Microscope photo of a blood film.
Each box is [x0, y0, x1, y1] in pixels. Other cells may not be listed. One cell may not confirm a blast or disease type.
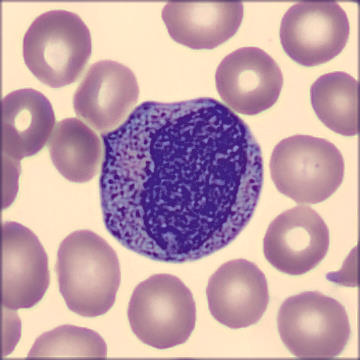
[95, 95, 266, 264]: acute promyelocytic leukemia (AML-M3) cell